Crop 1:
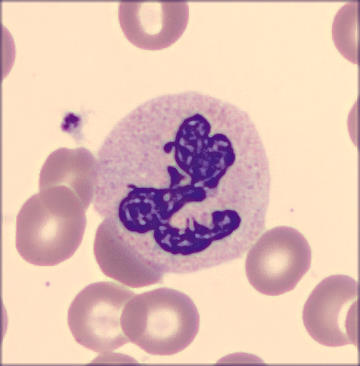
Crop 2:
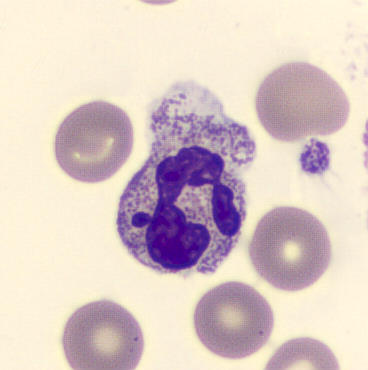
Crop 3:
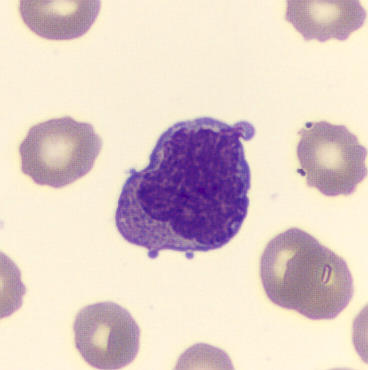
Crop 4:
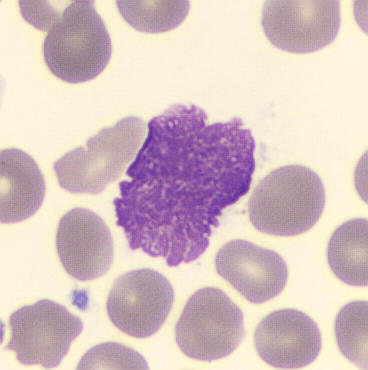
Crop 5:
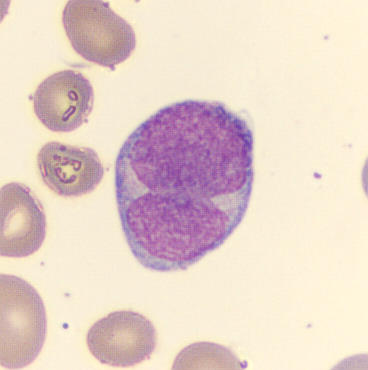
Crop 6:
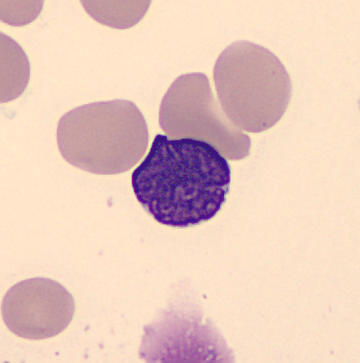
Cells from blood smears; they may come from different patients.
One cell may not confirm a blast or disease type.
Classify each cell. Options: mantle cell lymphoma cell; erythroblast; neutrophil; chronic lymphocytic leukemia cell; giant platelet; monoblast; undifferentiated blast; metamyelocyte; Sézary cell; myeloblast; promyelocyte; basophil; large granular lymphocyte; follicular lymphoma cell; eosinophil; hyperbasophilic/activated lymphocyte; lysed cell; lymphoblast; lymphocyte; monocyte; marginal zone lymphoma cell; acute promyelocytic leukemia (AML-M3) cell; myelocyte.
Crop 1: neutrophil
Crop 2: neutrophil
Crop 3: acute promyelocytic leukemia (AML-M3) cell
Crop 4: lysed cell
Crop 5: acute promyelocytic leukemia (AML-M3) cell
Crop 6: follicular lymphoma cell